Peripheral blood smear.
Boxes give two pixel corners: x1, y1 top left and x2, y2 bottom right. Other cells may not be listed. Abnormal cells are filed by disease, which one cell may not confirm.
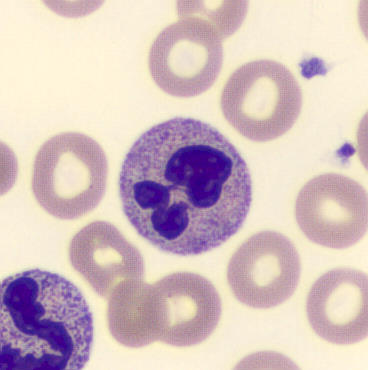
Neutrophil: x1=97 y1=107 x2=269 y2=259